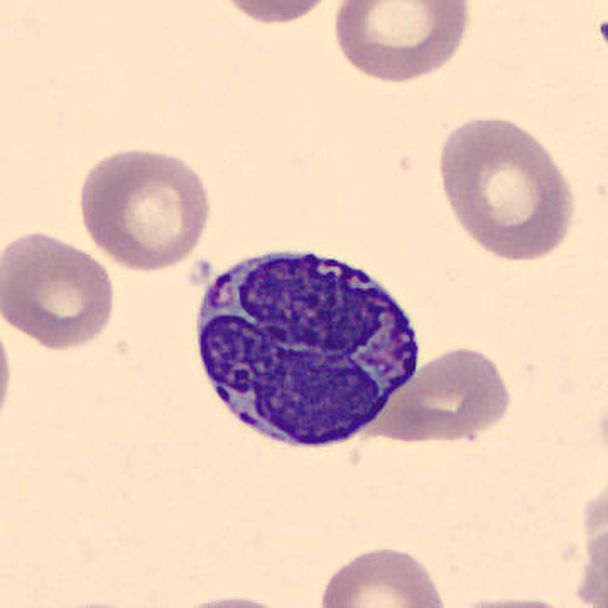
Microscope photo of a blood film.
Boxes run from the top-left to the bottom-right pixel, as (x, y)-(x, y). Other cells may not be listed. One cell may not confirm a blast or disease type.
Basophil: (194, 246)-(421, 451)